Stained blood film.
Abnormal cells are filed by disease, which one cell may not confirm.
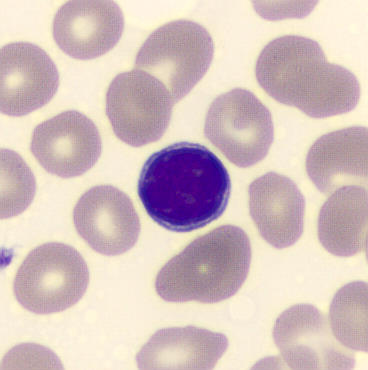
Cell type: chronic lymphocytic leukemia cell.